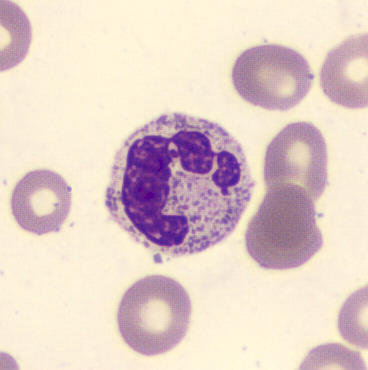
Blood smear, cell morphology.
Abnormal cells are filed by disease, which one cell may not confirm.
This is a neutrophil.